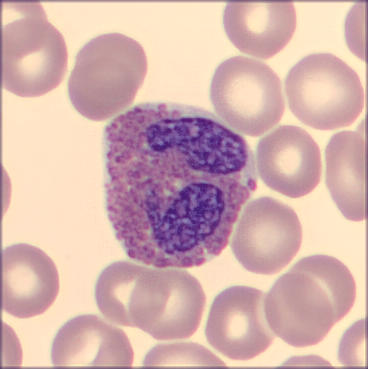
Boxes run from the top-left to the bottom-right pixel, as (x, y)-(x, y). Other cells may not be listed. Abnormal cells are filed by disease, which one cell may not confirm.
Stained blood film.
(100, 99)-(256, 271): eosinophil